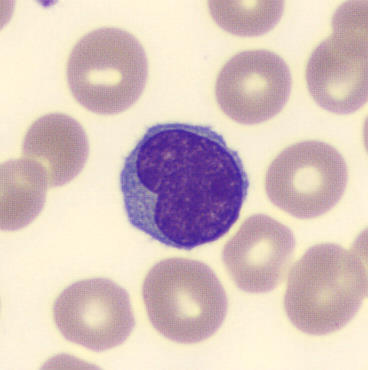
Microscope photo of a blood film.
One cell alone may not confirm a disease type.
This is a marginal zone lymphoma cell.